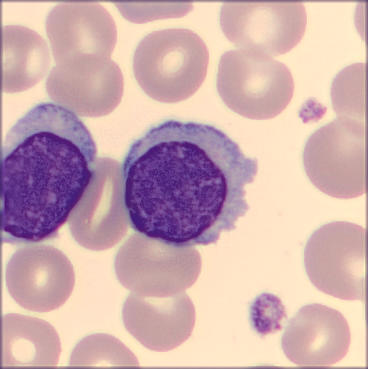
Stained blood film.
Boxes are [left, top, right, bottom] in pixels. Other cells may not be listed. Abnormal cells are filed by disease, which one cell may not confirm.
Chronic lymphocytic leukemia cell: [1, 102, 97, 242]
Chronic lymphocytic leukemia cell: [119, 116, 255, 249]